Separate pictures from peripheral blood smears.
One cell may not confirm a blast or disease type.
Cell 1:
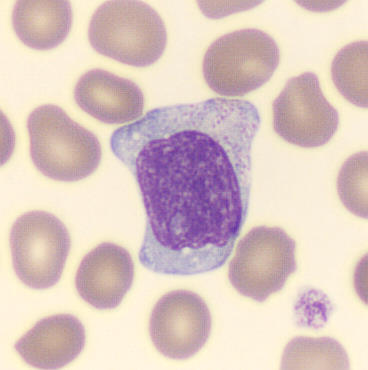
Large granular lymphocyte.
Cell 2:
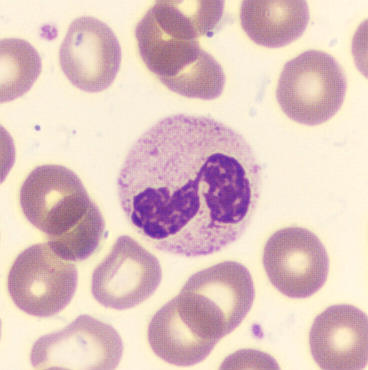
Neutrophil.
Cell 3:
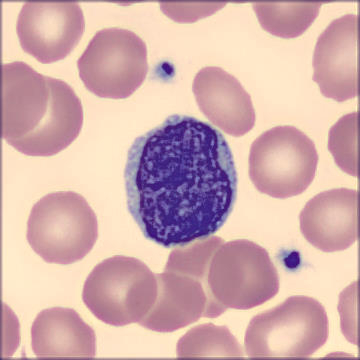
Chronic lymphocytic leukemia cell.
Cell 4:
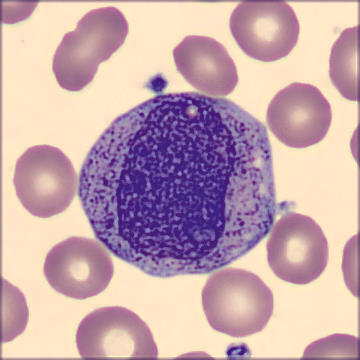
Acute promyelocytic leukemia (AML-M3) cell.